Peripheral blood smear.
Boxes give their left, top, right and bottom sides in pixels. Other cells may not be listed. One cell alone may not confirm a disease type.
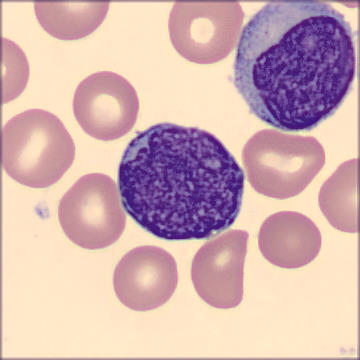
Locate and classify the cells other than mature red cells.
Undifferentiated blast: left=117, top=120, right=246, bottom=243
Lymphocyte: left=201, top=0, right=350, bottom=121